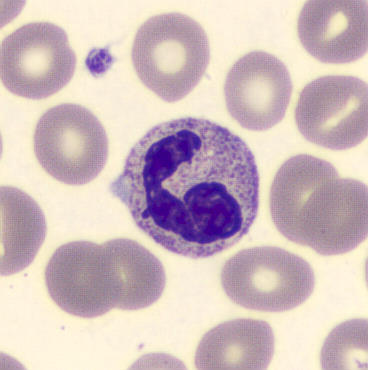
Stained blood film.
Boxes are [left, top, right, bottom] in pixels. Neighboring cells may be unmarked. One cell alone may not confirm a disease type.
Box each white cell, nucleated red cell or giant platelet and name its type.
Neutrophil: [113, 114, 262, 261]